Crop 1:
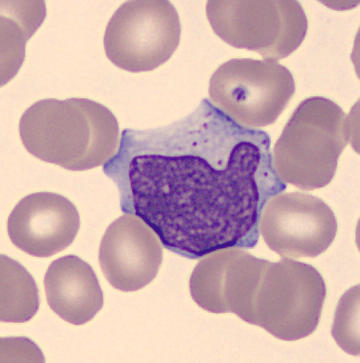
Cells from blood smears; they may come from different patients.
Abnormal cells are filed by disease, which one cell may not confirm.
Large granular lymphocyte.
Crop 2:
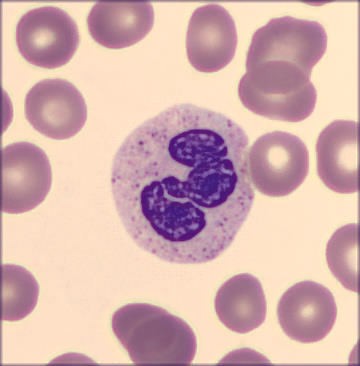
Neutrophil.
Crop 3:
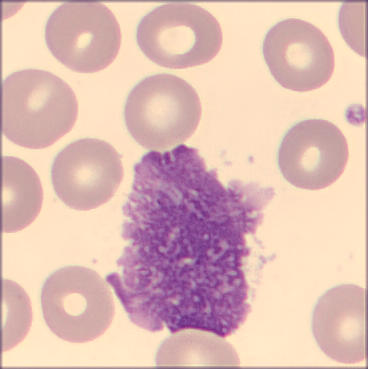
Lysed cell.
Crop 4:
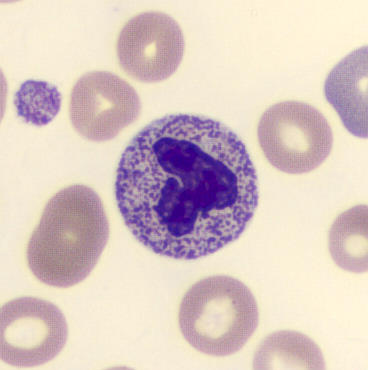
Neutrophil.
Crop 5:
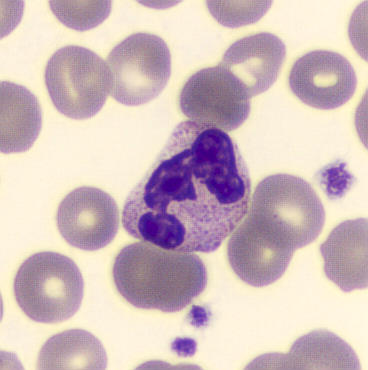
Neutrophil.
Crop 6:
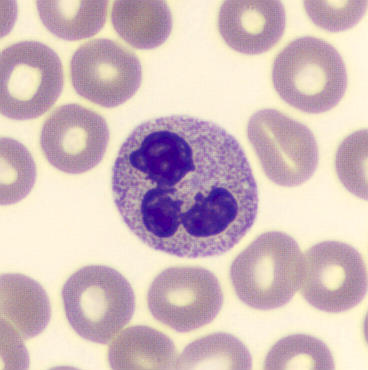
Neutrophil.